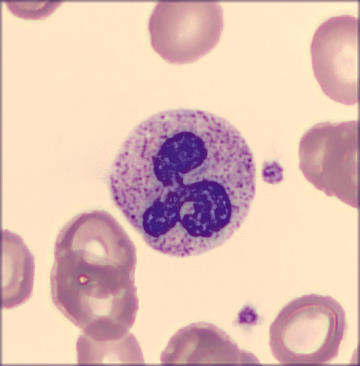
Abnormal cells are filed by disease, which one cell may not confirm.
Microscope photo of a blood film.
Neutrophil.